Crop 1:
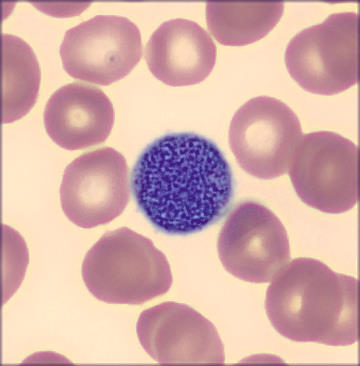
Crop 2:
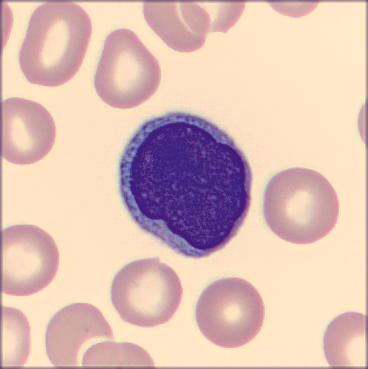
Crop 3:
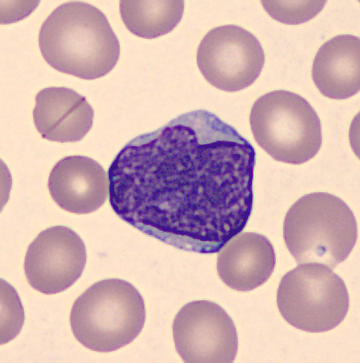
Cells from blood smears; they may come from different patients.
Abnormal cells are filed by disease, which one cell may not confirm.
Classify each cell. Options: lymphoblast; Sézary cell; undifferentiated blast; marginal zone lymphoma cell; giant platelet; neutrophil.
Crop 1: giant platelet
Crop 2: Sézary cell
Crop 3: lymphoblast